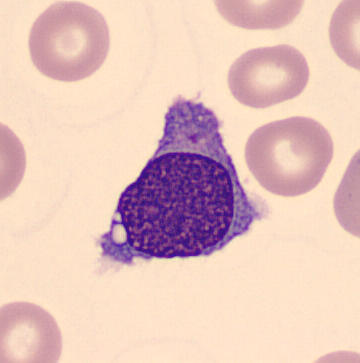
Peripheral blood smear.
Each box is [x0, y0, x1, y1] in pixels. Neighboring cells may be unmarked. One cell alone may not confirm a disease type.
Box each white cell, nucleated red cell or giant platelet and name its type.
Marginal zone lymphoma cell: [95, 99, 260, 269]